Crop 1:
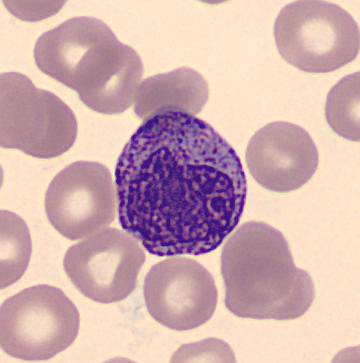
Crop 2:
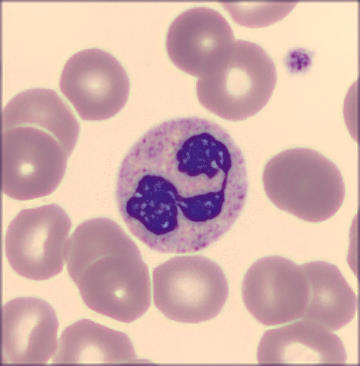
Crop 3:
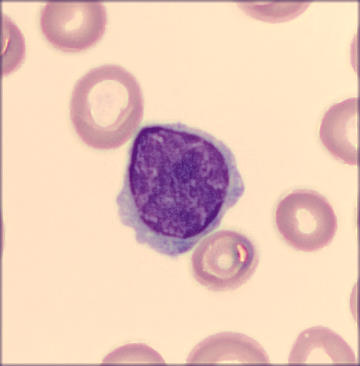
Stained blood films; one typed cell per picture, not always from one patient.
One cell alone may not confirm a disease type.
Crop 1: myelocyte
Crop 2: neutrophil
Crop 3: chronic lymphocytic leukemia cell